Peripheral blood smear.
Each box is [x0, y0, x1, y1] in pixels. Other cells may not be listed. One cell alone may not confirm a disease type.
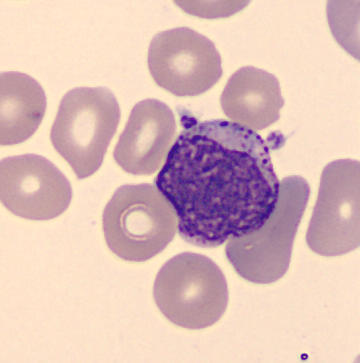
Myelocyte: [156, 117, 280, 246]